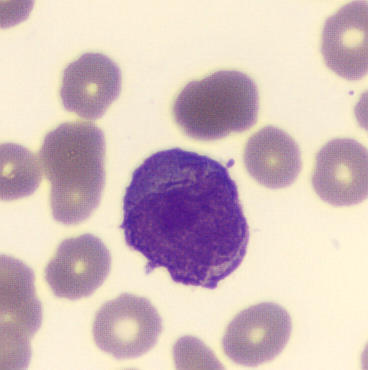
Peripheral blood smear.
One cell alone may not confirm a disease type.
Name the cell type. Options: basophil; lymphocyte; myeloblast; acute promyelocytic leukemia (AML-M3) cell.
Acute promyelocytic leukemia (AML-M3) cell.